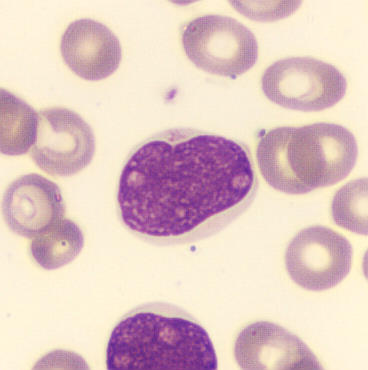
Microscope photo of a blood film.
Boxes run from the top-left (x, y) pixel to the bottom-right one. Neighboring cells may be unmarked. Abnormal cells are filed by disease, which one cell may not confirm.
Lymphoblast: (113, 123) to (259, 250)